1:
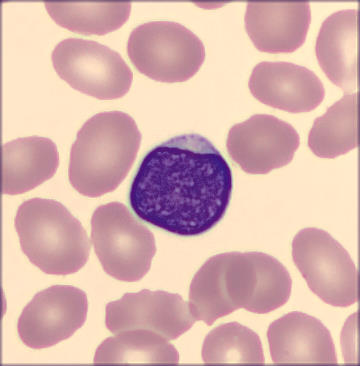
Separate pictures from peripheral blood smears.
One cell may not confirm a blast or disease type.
Lymphoblast.
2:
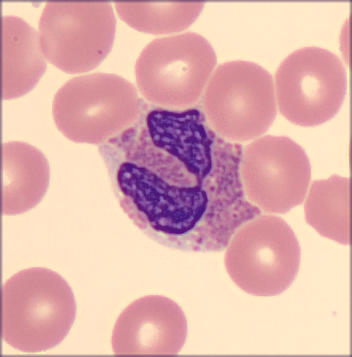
Eosinophil.
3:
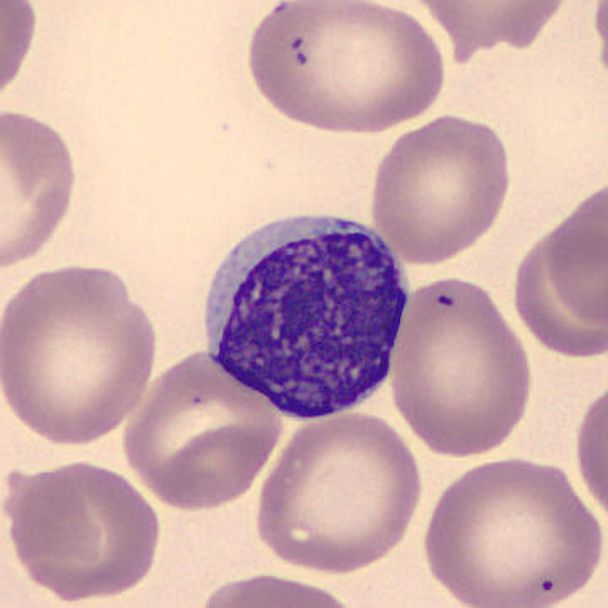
Lymphocyte.
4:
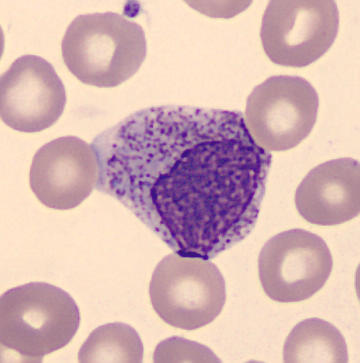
Promyelocyte.
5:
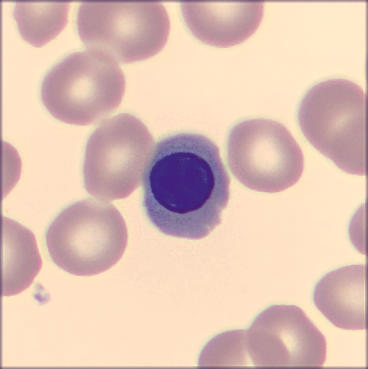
Erythroblast.
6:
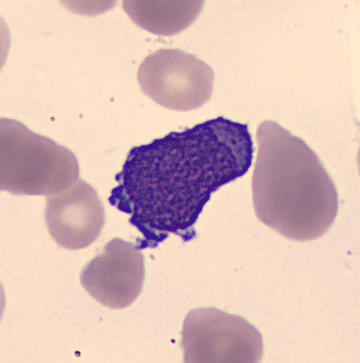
Acute promyelocytic leukemia (AML-M3) cell.
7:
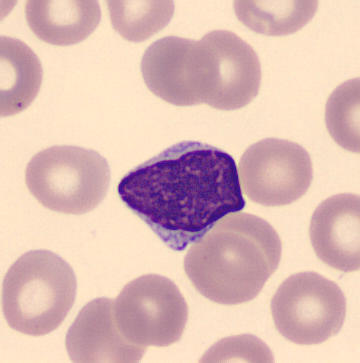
Chronic lymphocytic leukemia cell.
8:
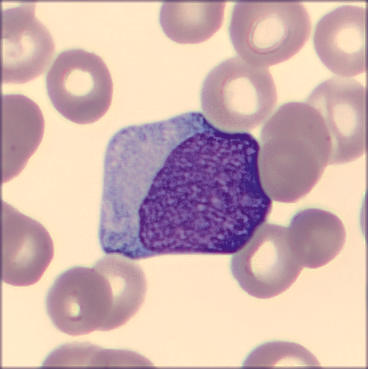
Myeloblast.